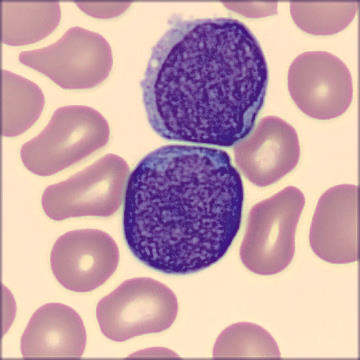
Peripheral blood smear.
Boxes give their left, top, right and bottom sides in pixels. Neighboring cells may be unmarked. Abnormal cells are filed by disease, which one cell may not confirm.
left=120, top=141, right=245, bottom=275: undifferentiated blast
left=140, top=14, right=270, bottom=148: undifferentiated blast